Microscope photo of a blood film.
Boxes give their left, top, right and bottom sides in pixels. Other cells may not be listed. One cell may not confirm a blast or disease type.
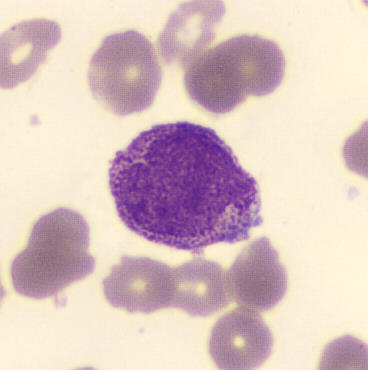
left=105, top=119, right=263, bottom=253: acute promyelocytic leukemia (AML-M3) cell